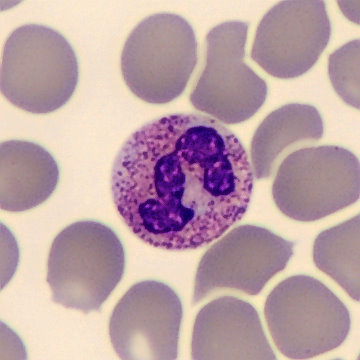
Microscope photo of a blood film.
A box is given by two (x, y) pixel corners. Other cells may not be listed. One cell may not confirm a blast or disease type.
(108, 110)-(255, 254): neutrophil